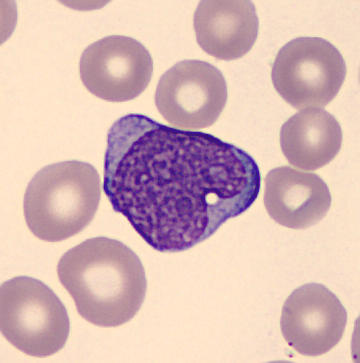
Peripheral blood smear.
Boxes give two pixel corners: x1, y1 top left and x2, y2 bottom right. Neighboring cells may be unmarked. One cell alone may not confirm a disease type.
Lymphoblast: x1=100 y1=112 x2=261 y2=254